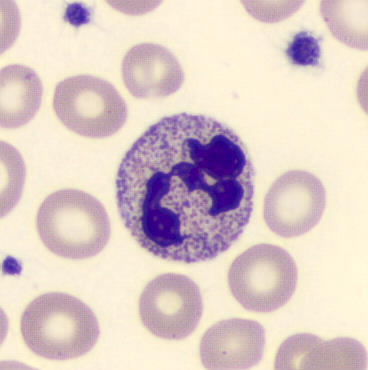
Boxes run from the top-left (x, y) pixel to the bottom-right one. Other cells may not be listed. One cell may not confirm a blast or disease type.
Blood smear, cell morphology.
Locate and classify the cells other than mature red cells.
Neutrophil: (112, 109) to (259, 266)